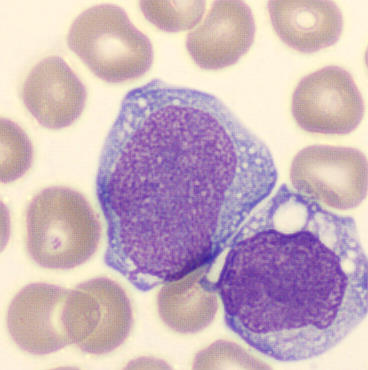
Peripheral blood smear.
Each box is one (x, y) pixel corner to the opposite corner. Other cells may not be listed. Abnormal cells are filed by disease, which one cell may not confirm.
(90, 70) to (279, 296): monoblast
(225, 237) to (339, 353): monoblast